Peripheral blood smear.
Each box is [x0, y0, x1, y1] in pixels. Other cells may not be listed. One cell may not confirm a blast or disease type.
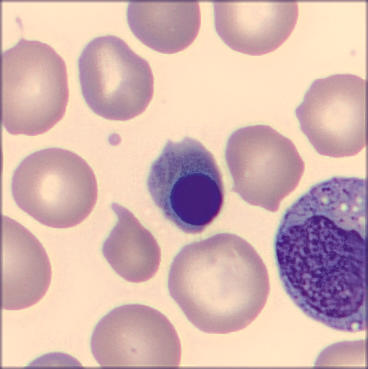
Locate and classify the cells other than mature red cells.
Erythroblast: [146, 137, 223, 233]
Monocyte: [265, 174, 368, 331]